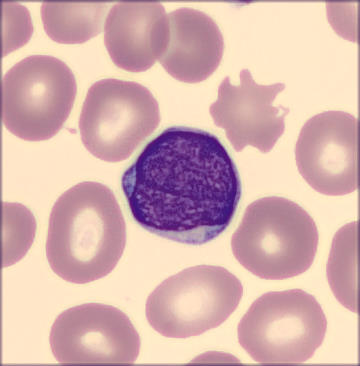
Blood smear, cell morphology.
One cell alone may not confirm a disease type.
The cell is a follicular lymphoma cell.